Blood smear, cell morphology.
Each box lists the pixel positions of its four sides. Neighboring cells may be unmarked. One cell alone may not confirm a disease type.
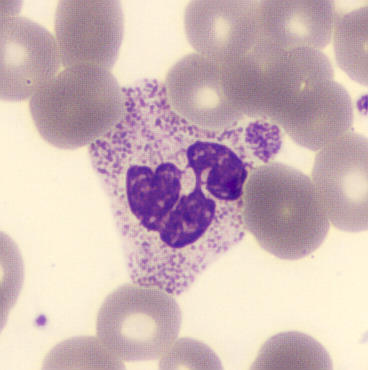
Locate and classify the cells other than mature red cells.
Neutrophil: left=87, top=75, right=252, bottom=299